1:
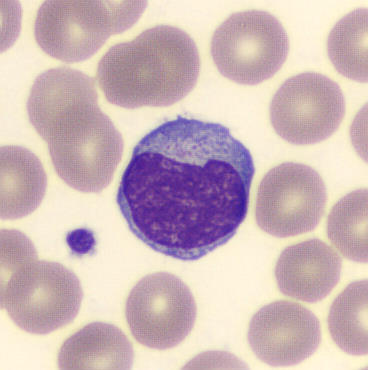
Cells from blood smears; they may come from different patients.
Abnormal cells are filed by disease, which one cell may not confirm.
Hyperbasophilic/activated lymphocyte.
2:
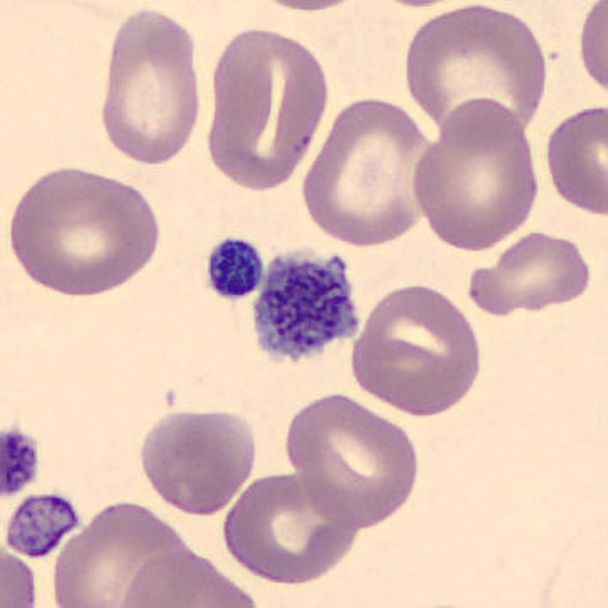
Giant platelet.
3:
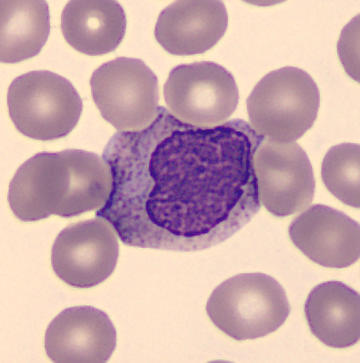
Myelocyte.
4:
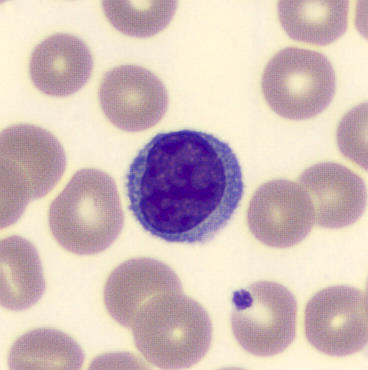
Lymphocyte.